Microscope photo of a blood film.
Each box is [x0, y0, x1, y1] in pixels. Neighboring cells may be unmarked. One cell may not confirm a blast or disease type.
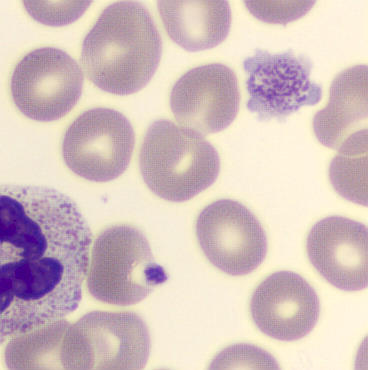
[232, 39, 324, 198]: giant platelet